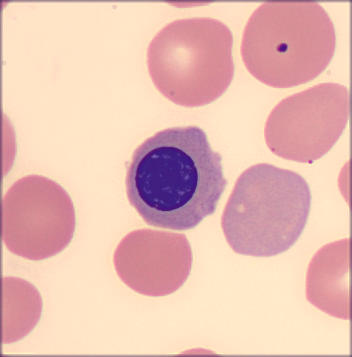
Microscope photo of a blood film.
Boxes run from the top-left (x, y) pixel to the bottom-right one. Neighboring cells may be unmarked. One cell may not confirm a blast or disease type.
(125, 124) to (224, 230): erythroblast